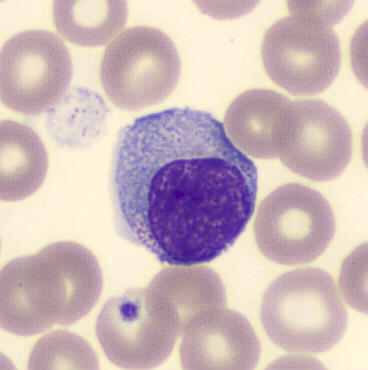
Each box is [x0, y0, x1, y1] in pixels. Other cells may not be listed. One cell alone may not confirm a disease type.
Microscope photo of a blood film.
Hyperbasophilic/activated lymphocyte: [106, 105, 258, 267]